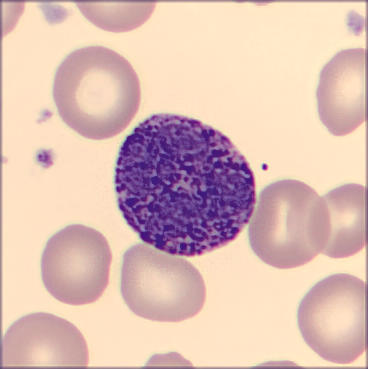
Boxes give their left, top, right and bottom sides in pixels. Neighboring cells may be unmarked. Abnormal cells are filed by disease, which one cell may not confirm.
Blood smear, cell morphology.
Basophil: left=110, top=109, right=256, bottom=257